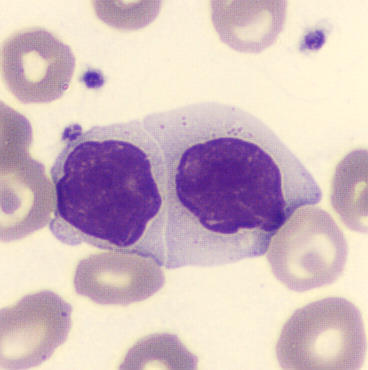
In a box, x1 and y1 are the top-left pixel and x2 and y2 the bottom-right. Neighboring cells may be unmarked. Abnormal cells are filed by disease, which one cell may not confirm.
Blood smear, cell morphology.
x1=46 y1=127 x2=162 y2=255: lymphocyte
x1=164 y1=103 x2=368 y2=268: large granular lymphocyte